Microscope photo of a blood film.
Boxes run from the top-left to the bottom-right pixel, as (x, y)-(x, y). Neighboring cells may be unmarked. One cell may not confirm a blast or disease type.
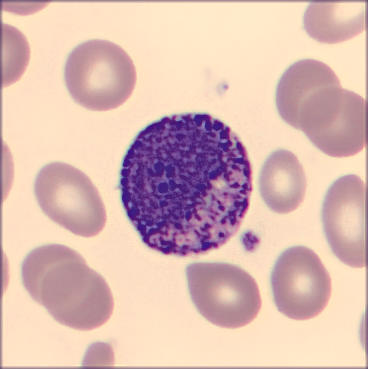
(115, 108)-(255, 259): basophil